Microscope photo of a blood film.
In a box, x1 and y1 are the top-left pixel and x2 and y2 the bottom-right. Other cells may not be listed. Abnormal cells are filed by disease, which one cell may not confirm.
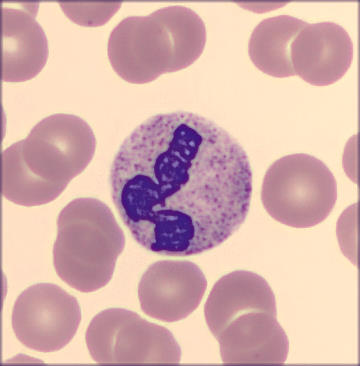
x1=109 y1=107 x2=252 y2=256: neutrophil